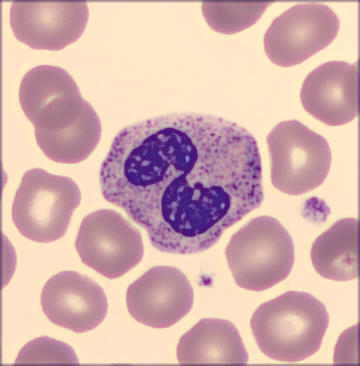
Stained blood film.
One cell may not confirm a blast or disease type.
Classified as a neutrophil.